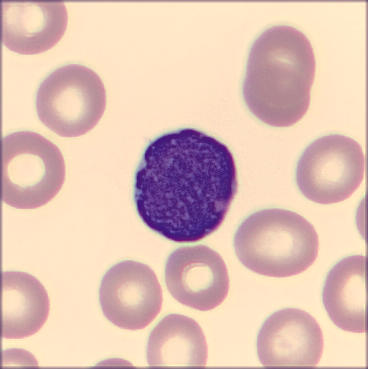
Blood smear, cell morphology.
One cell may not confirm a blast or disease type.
Classified as a lymphoblast.